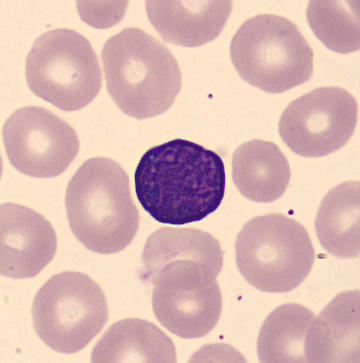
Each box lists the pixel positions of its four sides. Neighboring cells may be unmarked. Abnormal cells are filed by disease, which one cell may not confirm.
Blood smear, cell morphology.
left=131, top=134, right=226, bottom=225: follicular lymphoma cell